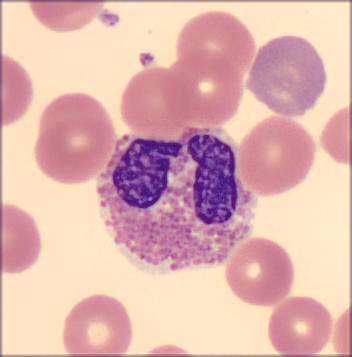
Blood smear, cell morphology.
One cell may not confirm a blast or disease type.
The cell is an eosinophil.